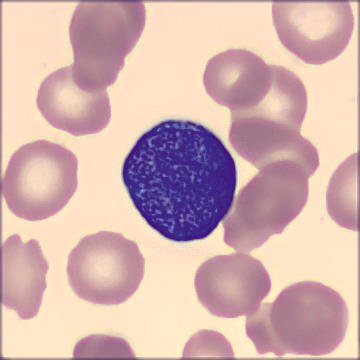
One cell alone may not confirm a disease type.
Stained blood film.
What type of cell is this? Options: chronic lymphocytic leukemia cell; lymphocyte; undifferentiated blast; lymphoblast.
Undifferentiated blast.